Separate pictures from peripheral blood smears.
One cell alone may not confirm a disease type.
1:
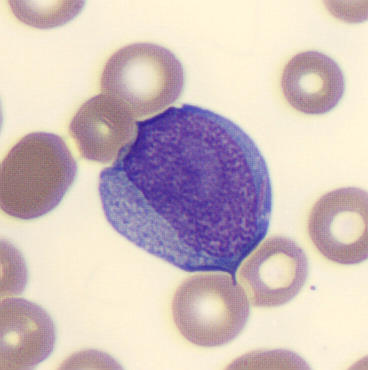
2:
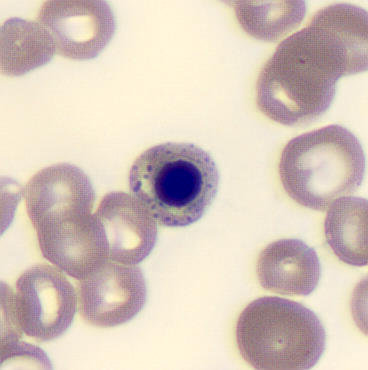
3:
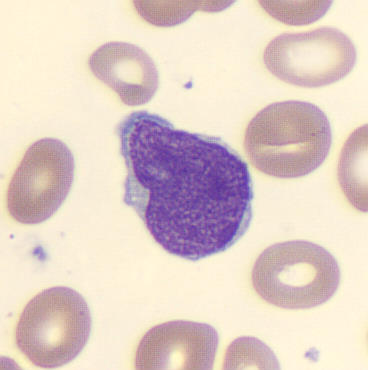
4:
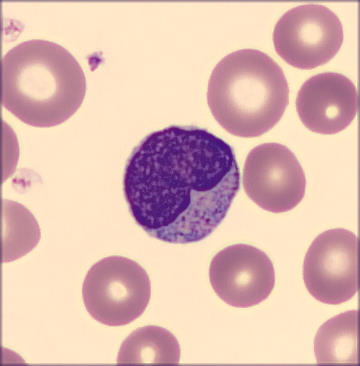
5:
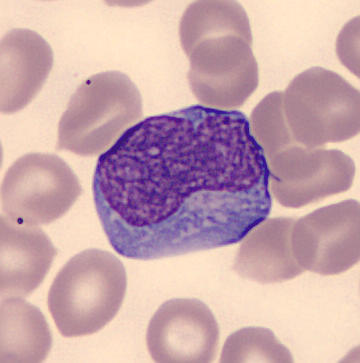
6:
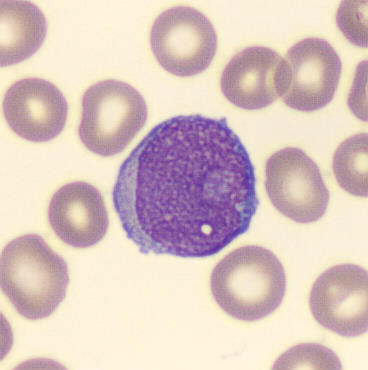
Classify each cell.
1: myeloblast
2: erythroblast
3: mantle cell lymphoma cell
4: metamyelocyte
5: hyperbasophilic/activated lymphocyte
6: undifferentiated blast